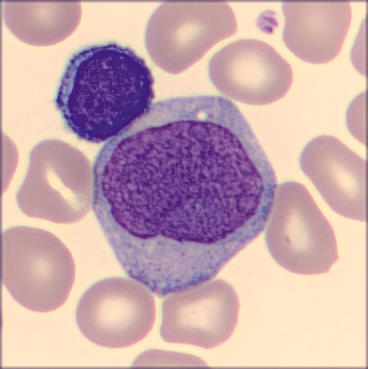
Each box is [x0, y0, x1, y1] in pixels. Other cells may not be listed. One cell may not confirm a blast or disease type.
Microscope photo of a blood film.
[45, 29, 147, 128]: lymphocyte
[90, 94, 274, 296]: monoblast